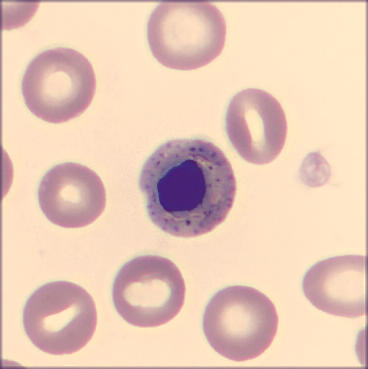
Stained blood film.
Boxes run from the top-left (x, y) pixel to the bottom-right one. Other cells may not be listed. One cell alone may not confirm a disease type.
(139, 136) to (235, 238): erythroblast